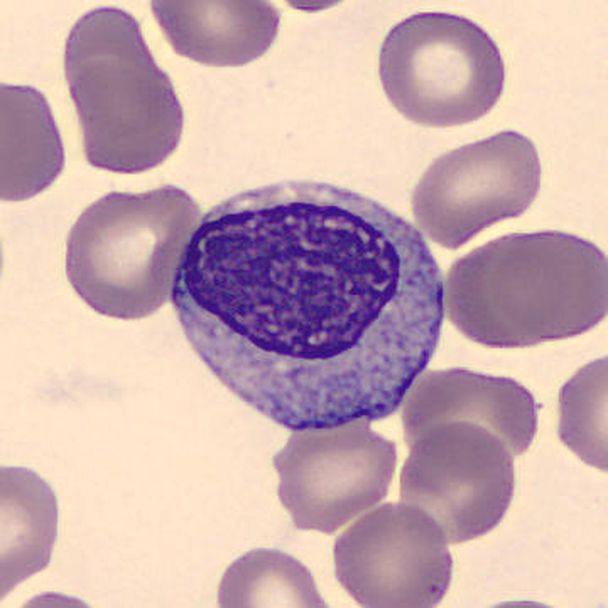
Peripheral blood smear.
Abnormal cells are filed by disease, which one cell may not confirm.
Myelocyte.